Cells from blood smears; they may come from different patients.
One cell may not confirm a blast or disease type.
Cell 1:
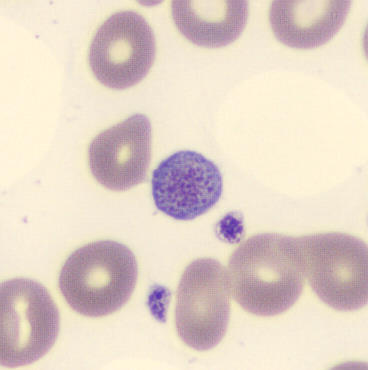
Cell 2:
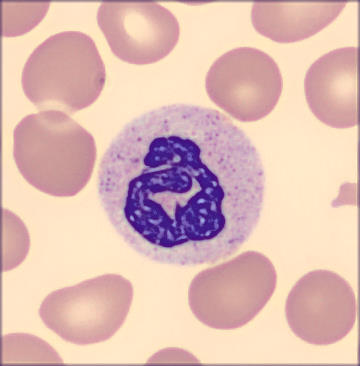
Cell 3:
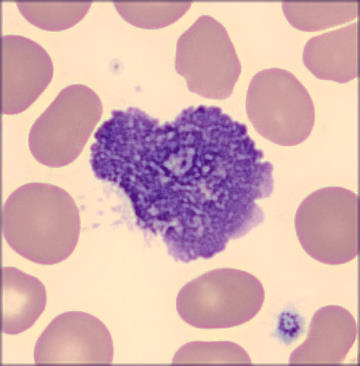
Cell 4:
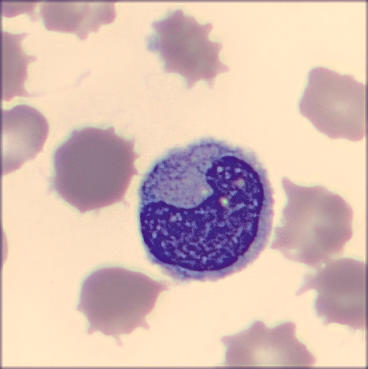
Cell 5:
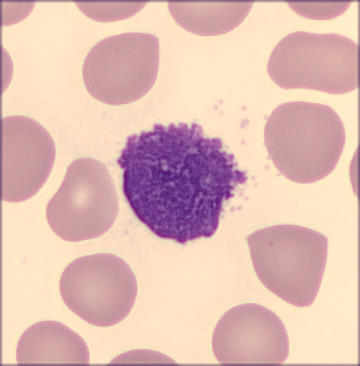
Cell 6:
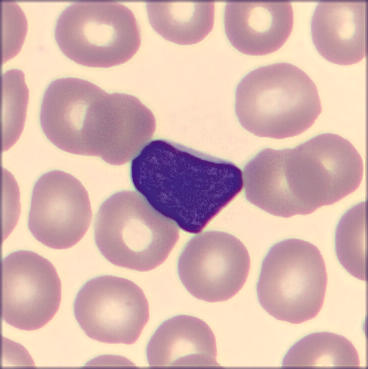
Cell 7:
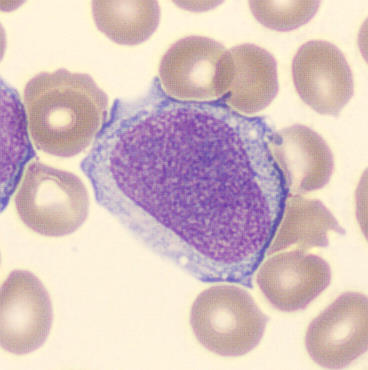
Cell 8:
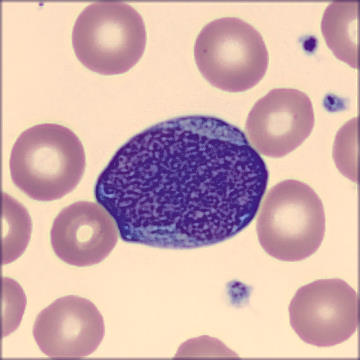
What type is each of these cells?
Cell 1: giant platelet
Cell 2: neutrophil
Cell 3: lysed cell
Cell 4: monocyte
Cell 5: lysed cell
Cell 6: follicular lymphoma cell
Cell 7: monoblast
Cell 8: myeloblast